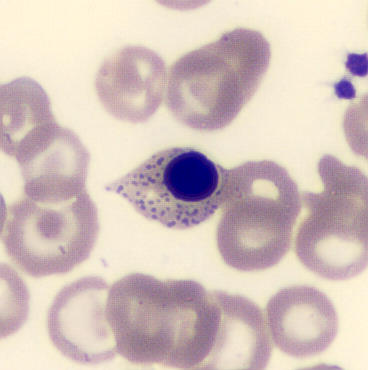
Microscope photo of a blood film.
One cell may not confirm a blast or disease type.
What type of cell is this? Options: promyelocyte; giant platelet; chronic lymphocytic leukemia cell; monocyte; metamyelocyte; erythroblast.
The cell is an erythroblast.